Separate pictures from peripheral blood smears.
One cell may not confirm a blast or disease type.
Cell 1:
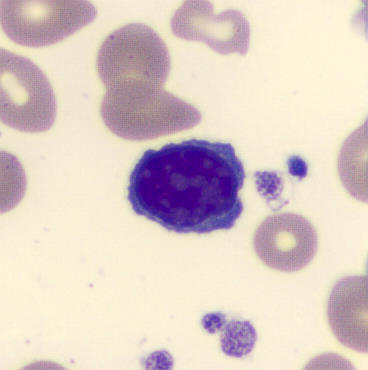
Lymphocyte.
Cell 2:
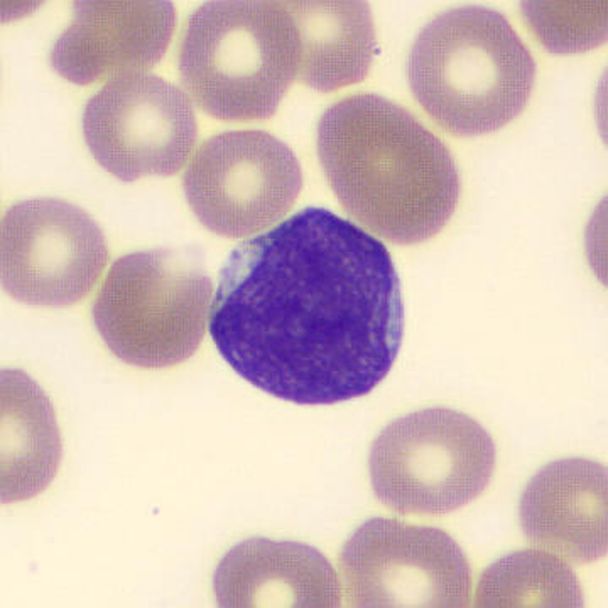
Myeloblast.
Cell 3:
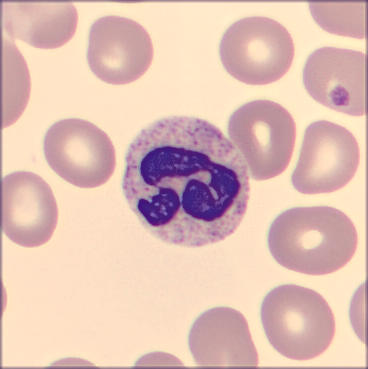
Neutrophil.
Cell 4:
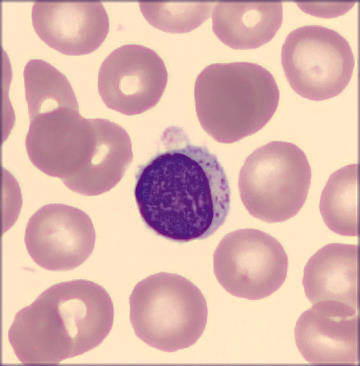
Large granular lymphocyte.
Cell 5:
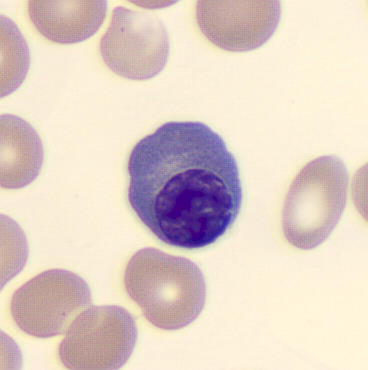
Erythroblast.
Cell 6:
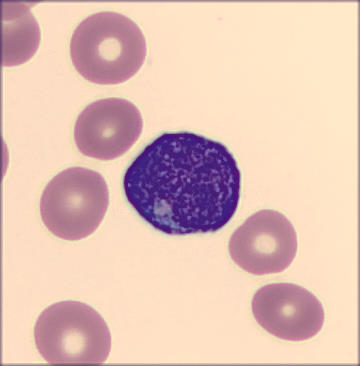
Lymphoblast.